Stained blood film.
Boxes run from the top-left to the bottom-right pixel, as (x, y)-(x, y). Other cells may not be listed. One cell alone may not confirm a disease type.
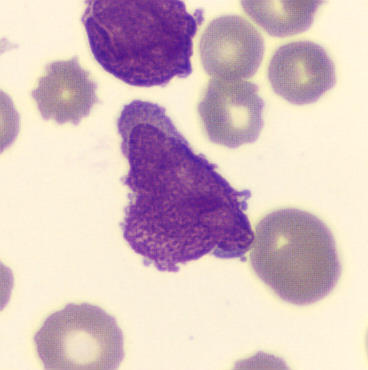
Acute promyelocytic leukemia (AML-M3) cell: (114, 103)-(254, 271)